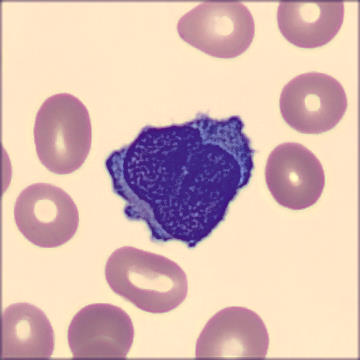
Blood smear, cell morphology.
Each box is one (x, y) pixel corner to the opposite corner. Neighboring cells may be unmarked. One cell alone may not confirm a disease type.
Acute promyelocytic leukemia (AML-M3) cell: (105, 112) to (255, 249)